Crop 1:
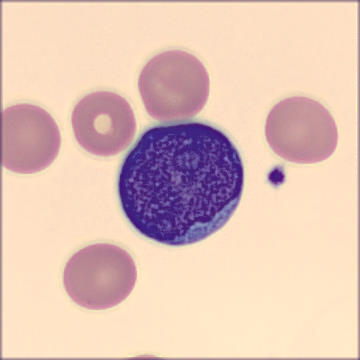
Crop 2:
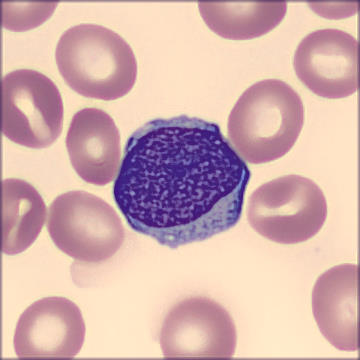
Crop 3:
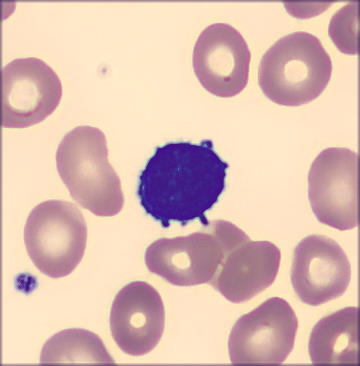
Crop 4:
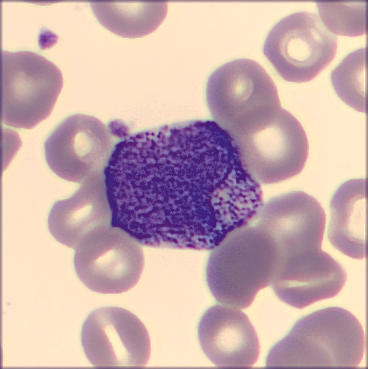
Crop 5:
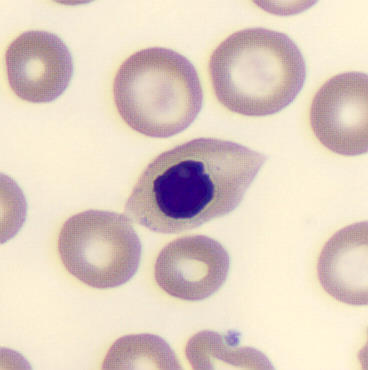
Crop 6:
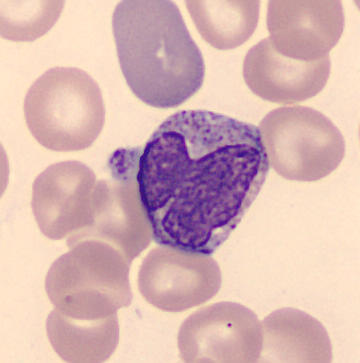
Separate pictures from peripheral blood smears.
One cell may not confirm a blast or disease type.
Crop 1: lymphoblast
Crop 2: undifferentiated blast
Crop 3: lymphocyte
Crop 4: myelocyte
Crop 5: erythroblast
Crop 6: metamyelocyte